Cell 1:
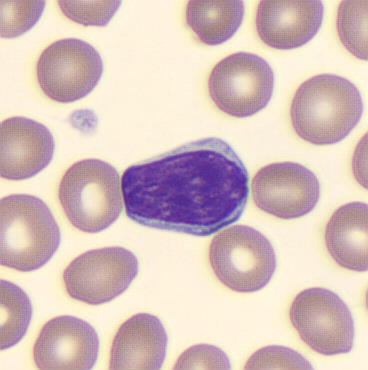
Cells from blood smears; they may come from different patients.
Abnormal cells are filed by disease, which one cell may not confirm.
Chronic lymphocytic leukemia cell.
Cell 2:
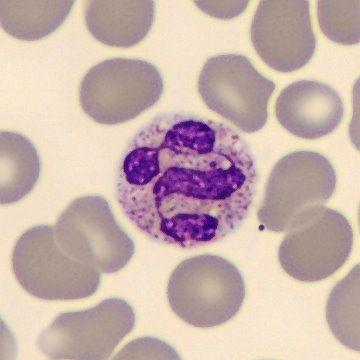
Neutrophil.